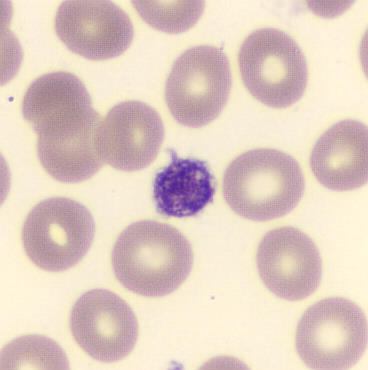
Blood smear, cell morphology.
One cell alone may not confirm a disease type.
Classified as a giant platelet.